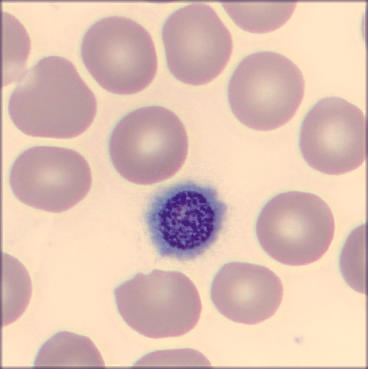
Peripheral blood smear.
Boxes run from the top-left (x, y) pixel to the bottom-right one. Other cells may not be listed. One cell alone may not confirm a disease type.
Giant platelet: (143, 178) to (227, 260)